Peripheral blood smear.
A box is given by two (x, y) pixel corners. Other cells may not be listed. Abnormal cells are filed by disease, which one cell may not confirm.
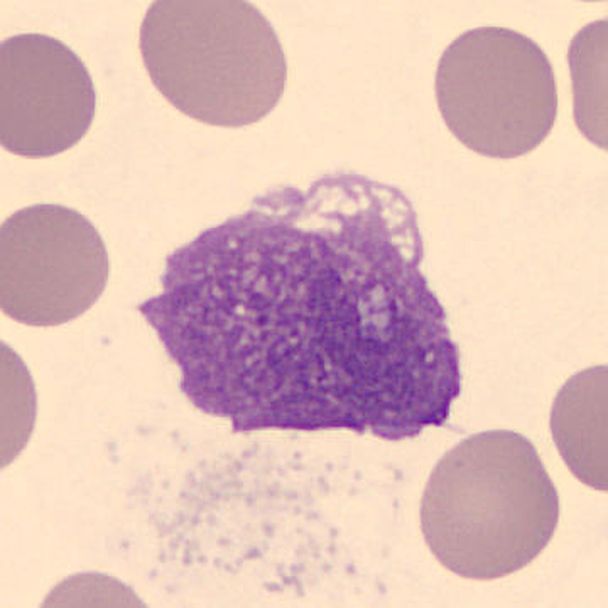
(141, 172)-(458, 441): lysed cell